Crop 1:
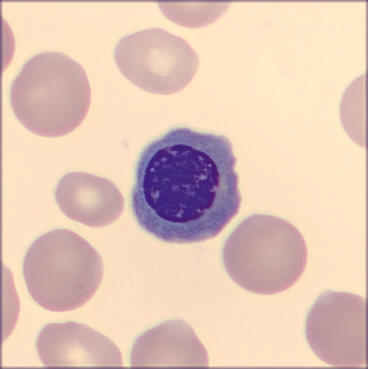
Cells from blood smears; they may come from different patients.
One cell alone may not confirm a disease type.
Erythroblast.
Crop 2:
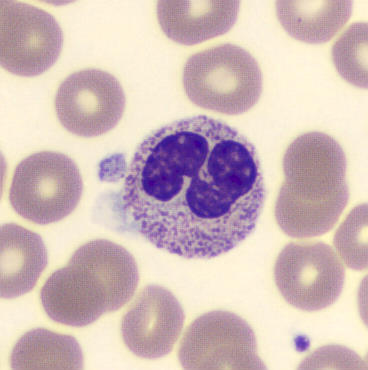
Neutrophil.